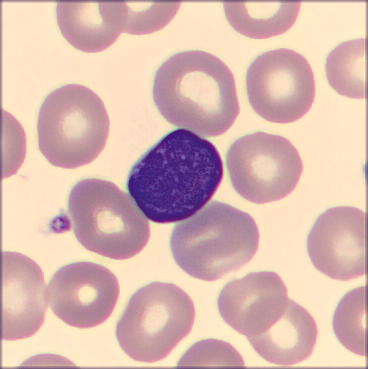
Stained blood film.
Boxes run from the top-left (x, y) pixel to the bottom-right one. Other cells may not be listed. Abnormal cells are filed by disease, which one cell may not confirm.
(124, 126) to (222, 222): follicular lymphoma cell